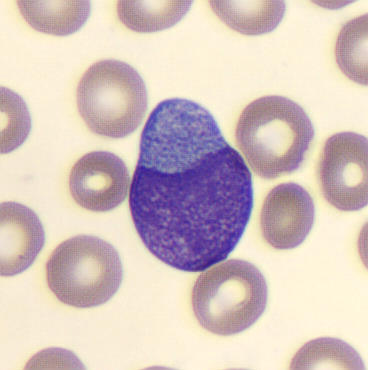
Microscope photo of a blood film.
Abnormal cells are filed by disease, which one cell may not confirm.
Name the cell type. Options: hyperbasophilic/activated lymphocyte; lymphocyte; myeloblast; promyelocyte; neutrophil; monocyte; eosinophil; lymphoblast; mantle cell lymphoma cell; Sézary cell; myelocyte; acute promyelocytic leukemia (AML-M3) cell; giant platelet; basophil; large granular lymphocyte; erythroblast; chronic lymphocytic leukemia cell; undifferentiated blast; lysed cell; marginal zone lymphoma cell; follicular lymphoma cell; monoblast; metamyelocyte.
Myeloblast.